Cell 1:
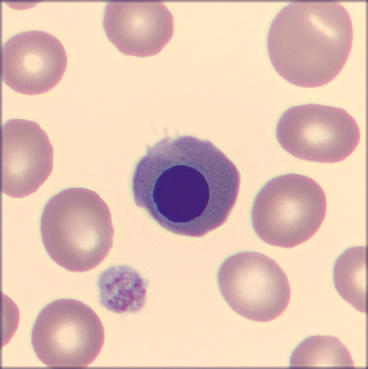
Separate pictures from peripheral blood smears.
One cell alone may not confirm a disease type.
Erythroblast.
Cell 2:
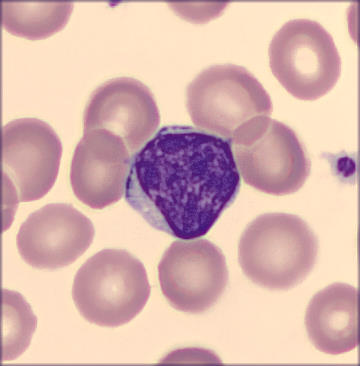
Chronic lymphocytic leukemia cell.